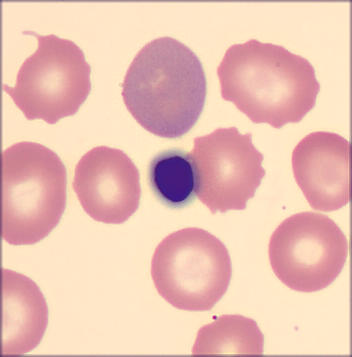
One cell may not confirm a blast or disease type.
Stained blood film.
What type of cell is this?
Erythroblast.